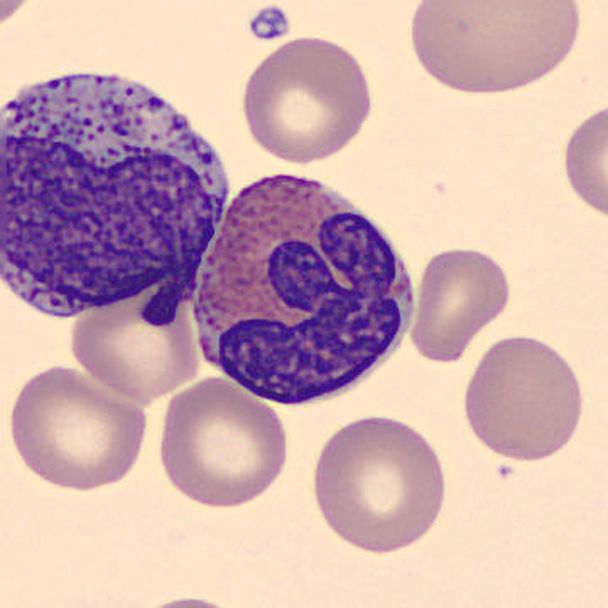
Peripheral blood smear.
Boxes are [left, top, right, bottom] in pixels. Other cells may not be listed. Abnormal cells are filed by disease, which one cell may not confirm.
Myelocyte: [0, 70, 180, 322]
Eosinophil: [191, 170, 412, 408]